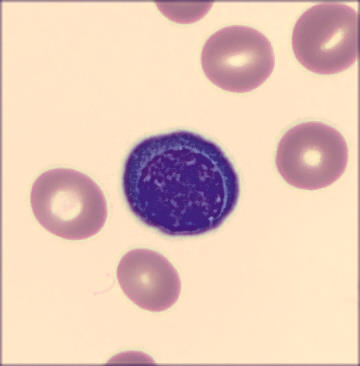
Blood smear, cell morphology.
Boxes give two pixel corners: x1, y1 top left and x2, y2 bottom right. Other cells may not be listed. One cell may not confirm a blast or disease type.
x1=121 y1=128 x2=240 y2=238: erythroblast